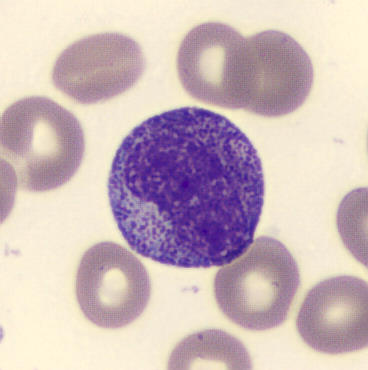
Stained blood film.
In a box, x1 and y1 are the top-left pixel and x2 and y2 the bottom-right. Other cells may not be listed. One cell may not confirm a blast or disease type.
x1=104 y1=105 x2=269 y2=269: promyelocyte